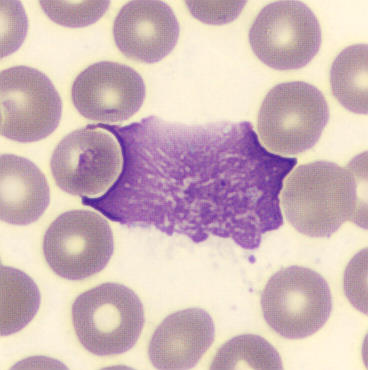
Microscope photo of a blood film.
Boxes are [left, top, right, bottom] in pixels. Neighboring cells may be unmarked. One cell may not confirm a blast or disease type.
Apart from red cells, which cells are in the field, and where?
Lysed cell: [84, 116, 293, 249]